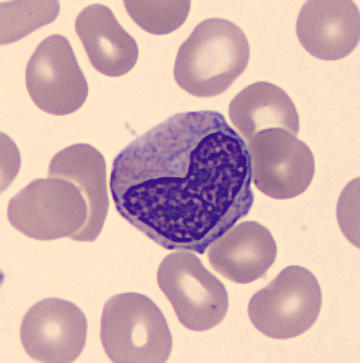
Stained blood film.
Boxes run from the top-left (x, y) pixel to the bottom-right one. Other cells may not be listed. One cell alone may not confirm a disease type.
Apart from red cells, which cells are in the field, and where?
Metamyelocyte: (108, 108) to (255, 255)